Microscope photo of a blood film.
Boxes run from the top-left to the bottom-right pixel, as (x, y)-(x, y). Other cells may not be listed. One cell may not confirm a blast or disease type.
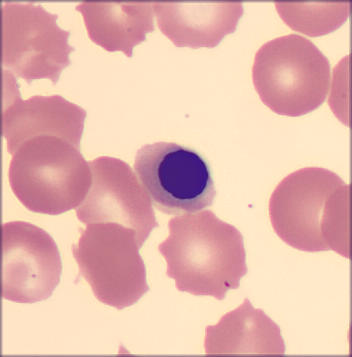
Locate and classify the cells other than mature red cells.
Erythroblast: (134, 140)-(217, 213)